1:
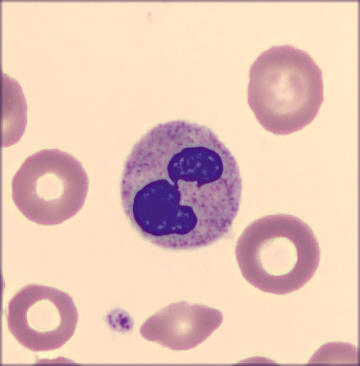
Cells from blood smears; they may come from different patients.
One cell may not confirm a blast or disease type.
Neutrophil.
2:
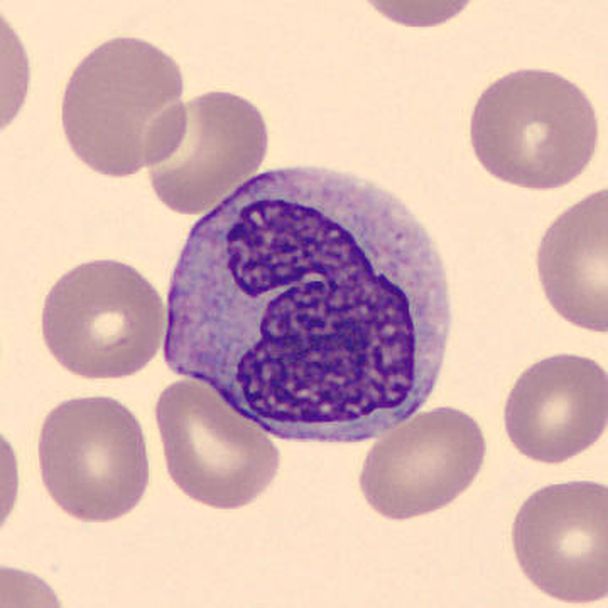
Monocyte.
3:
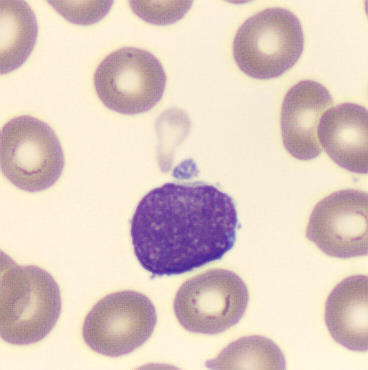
Lymphoblast.
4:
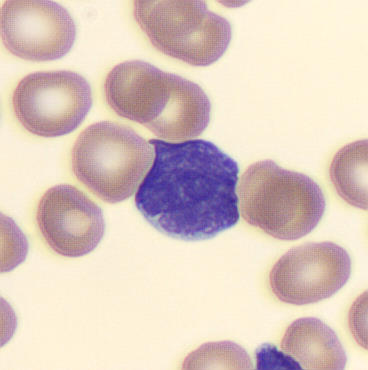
Lymphoblast.
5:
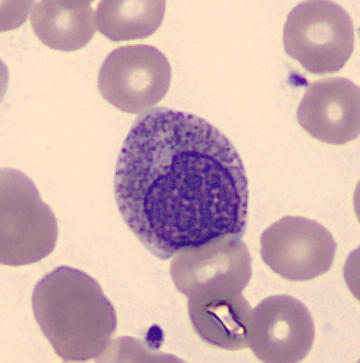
Myelocyte.
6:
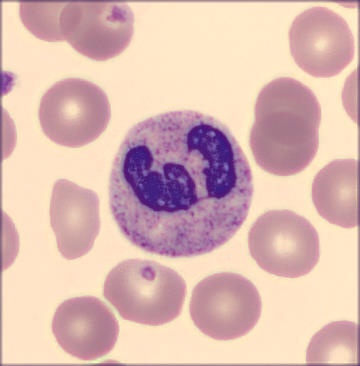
Neutrophil.
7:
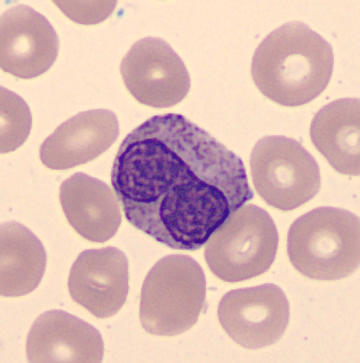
Metamyelocyte.
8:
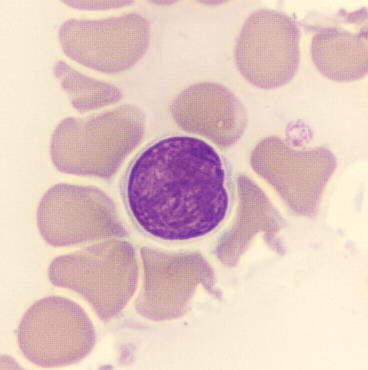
Sézary cell.